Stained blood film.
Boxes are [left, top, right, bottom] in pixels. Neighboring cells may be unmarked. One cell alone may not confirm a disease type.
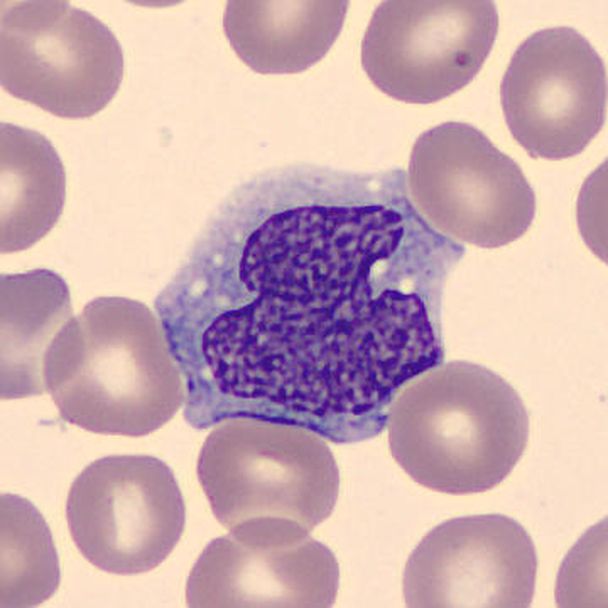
Monocyte: [154, 160, 462, 451]